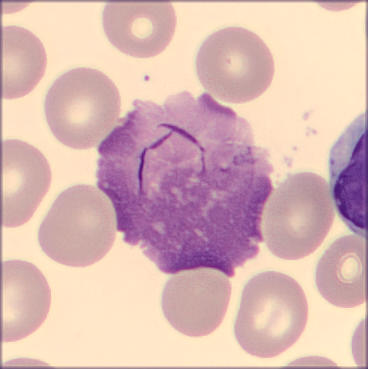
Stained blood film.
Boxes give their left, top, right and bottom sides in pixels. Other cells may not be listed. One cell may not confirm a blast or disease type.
Lysed cell: left=93, top=92, right=274, bottom=279